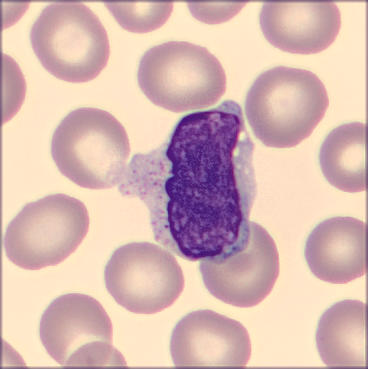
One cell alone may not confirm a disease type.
Peripheral blood smear.
Large granular lymphocyte.